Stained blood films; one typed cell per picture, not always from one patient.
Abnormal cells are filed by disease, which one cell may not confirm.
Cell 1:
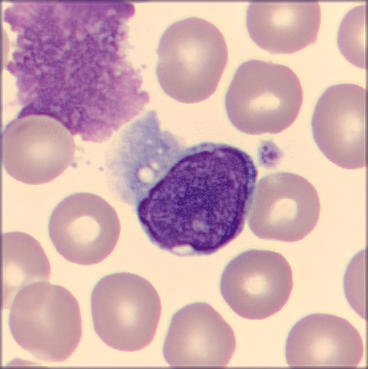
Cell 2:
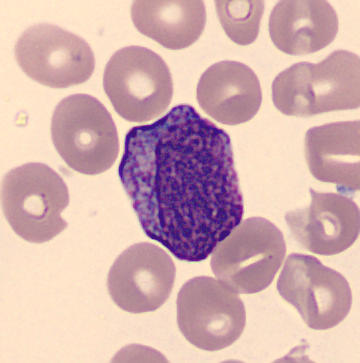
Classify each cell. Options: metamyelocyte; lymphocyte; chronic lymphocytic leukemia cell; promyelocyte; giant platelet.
Cell 1: chronic lymphocytic leukemia cell
Cell 2: promyelocyte